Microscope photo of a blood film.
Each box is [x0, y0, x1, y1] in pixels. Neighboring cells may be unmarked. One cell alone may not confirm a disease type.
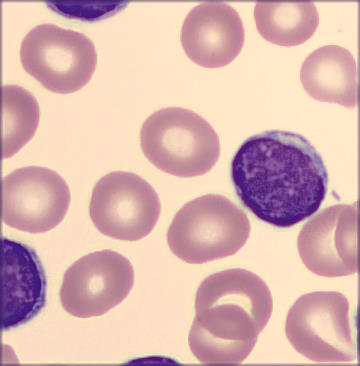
[90, 353, 208, 365]: chronic lymphocytic leukemia cell
[230, 126, 327, 228]: chronic lymphocytic leukemia cell